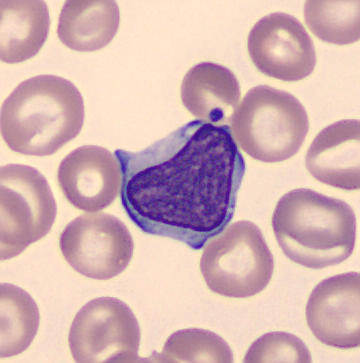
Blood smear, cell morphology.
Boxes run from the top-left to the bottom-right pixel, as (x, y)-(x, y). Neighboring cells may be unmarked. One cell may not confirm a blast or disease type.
(119, 116)-(247, 251): lymphocyte